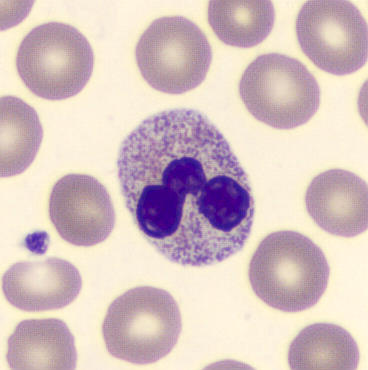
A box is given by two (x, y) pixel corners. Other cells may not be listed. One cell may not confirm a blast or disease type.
Peripheral blood smear.
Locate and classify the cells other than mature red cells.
Neutrophil: (114, 106)-(258, 269)